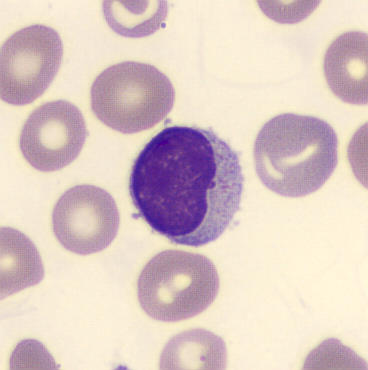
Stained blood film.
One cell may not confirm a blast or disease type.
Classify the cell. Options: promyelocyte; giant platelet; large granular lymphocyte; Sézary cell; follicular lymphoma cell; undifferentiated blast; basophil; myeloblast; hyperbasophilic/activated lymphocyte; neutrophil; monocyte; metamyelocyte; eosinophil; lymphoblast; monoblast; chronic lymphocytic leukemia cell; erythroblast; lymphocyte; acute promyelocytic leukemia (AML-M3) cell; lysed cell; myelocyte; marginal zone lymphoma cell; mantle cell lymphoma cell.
This is a lymphocyte.